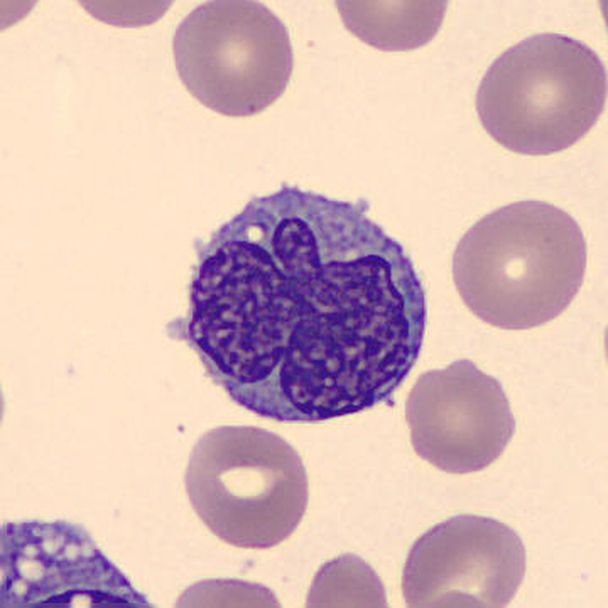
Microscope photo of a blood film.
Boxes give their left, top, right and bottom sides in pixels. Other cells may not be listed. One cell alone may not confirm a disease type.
left=181, top=178, right=429, bottom=425: monocyte